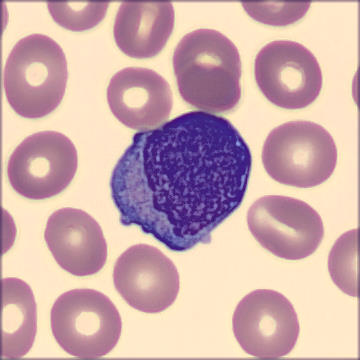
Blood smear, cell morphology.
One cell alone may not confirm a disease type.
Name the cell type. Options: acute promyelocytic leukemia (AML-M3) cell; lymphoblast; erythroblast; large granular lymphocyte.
Acute promyelocytic leukemia (AML-M3) cell.